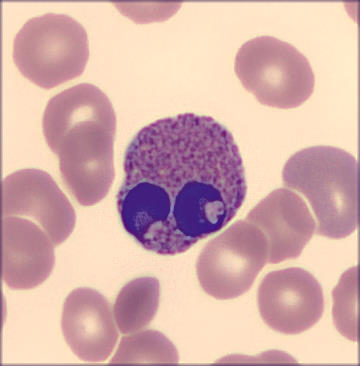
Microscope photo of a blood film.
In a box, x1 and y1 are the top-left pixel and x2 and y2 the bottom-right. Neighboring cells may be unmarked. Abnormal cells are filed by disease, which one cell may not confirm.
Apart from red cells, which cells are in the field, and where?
Eosinophil: x1=115 y1=111 x2=249 y2=258